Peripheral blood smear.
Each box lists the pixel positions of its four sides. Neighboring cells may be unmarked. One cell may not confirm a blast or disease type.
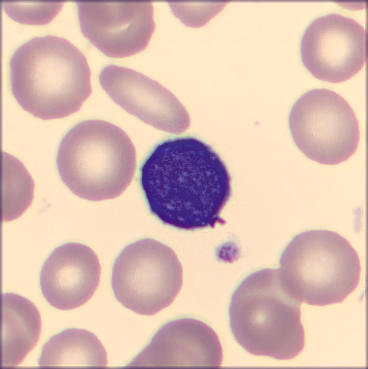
left=138, top=135, right=230, bottom=231: lymphocyte